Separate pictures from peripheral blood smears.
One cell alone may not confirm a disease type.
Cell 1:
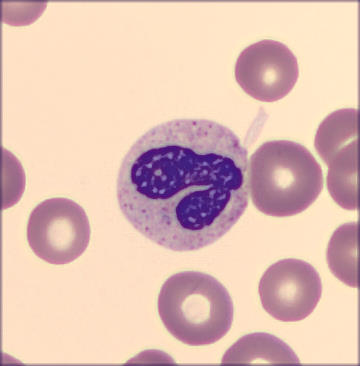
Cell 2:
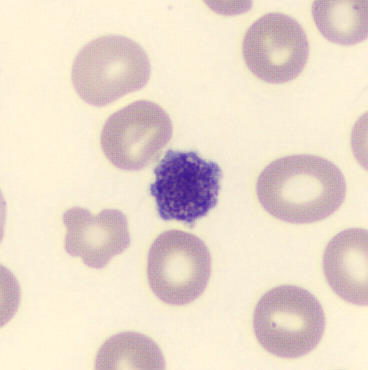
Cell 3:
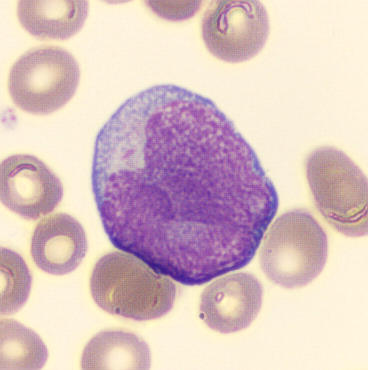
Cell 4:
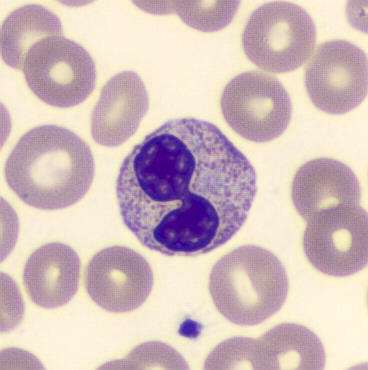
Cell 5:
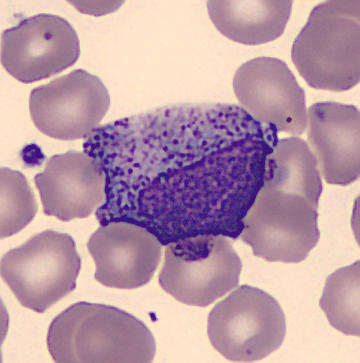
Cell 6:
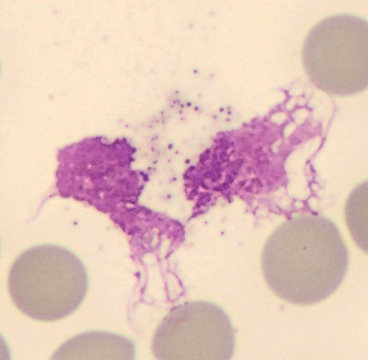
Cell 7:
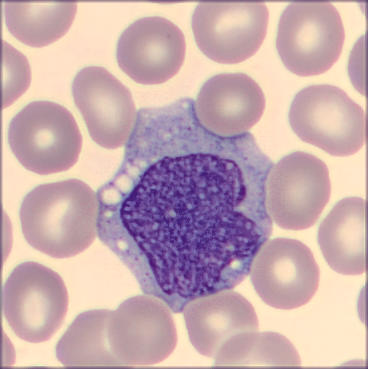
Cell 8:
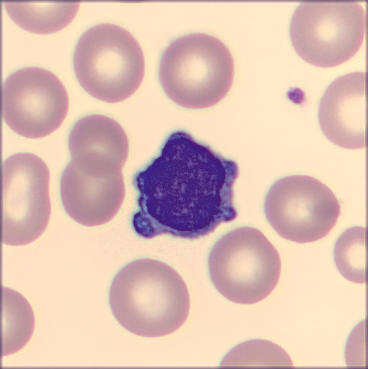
Cell 1: neutrophil
Cell 2: giant platelet
Cell 3: acute promyelocytic leukemia (AML-M3) cell
Cell 4: neutrophil
Cell 5: promyelocyte
Cell 6: lysed cell
Cell 7: monocyte
Cell 8: lymphocyte